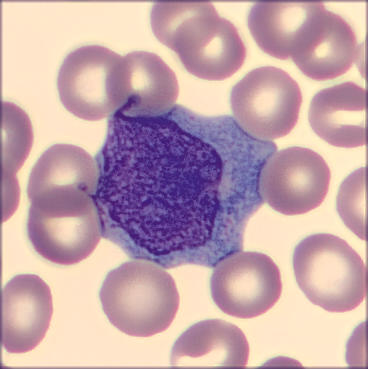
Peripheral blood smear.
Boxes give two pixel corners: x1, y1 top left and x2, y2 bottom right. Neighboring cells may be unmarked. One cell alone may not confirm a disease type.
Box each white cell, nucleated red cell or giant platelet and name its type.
Monoblast: x1=90 y1=100 x2=274 y2=272